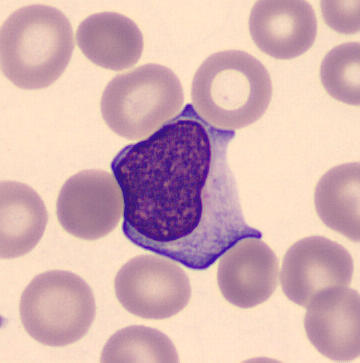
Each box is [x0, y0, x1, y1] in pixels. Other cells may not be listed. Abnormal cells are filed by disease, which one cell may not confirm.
Blood smear, cell morphology.
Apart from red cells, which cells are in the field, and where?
Hyperbasophilic/activated lymphocyte: [107, 104, 247, 270]